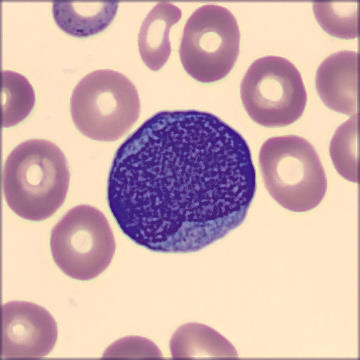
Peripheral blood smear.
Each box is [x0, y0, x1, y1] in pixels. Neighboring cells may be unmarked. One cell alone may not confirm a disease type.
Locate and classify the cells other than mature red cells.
Acute promyelocytic leukemia (AML-M3) cell: [105, 107, 258, 255]